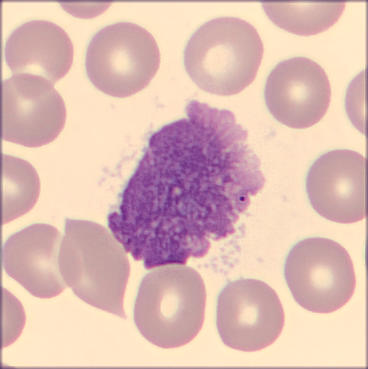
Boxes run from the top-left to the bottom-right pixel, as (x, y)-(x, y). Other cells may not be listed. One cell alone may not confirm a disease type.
Peripheral blood smear.
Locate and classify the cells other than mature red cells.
Lysed cell: (107, 102)-(262, 268)